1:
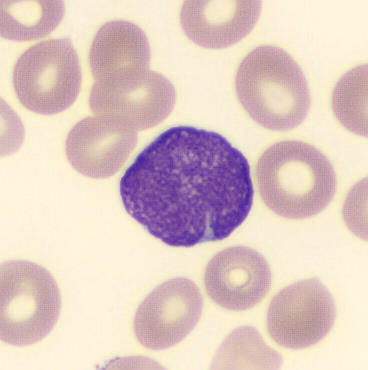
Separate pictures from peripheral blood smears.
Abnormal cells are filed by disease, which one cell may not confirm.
Mantle cell lymphoma cell.
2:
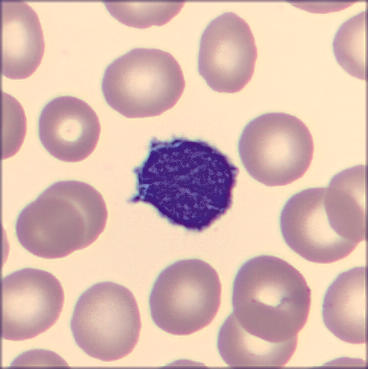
Lymphocyte.